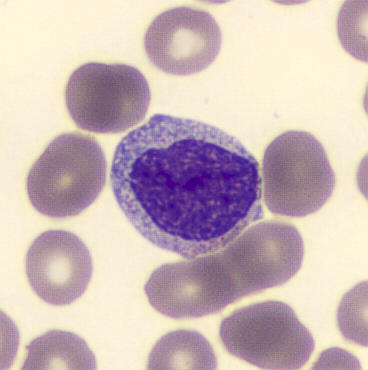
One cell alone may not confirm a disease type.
Microscope photo of a blood film.
The cell is a myelocyte.